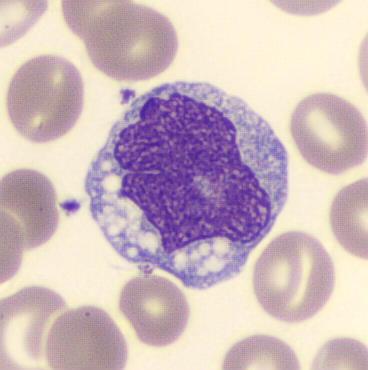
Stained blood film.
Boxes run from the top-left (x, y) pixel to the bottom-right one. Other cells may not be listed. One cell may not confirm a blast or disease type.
(84, 77) to (288, 292): monocyte